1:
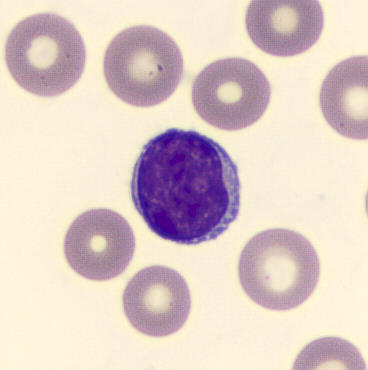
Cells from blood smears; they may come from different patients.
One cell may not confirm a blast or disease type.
Chronic lymphocytic leukemia cell.
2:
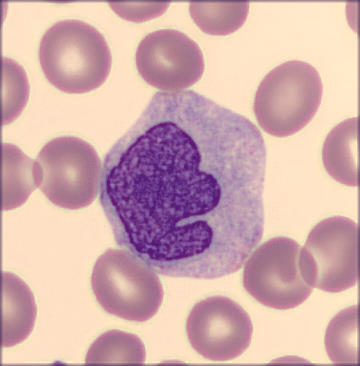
Monocyte.
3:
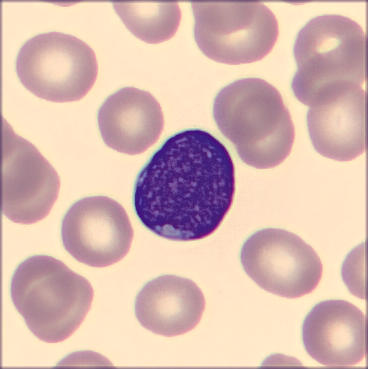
Lymphoblast.